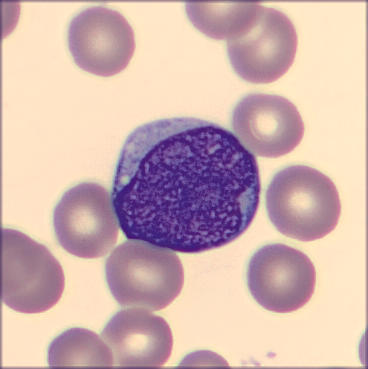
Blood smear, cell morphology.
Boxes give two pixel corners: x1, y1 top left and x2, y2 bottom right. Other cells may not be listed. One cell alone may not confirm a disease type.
Lymphoblast: x1=108 y1=115 x2=262 y2=256